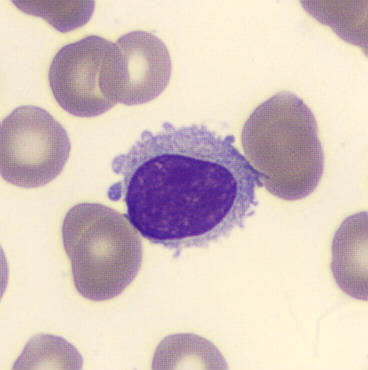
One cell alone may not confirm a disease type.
Stained blood film.
Classified as a hyperbasophilic/activated lymphocyte.